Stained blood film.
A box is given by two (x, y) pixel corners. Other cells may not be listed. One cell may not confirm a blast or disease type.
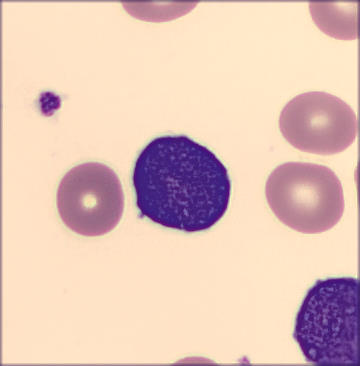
Lymphoblast: (130, 132)-(231, 234)